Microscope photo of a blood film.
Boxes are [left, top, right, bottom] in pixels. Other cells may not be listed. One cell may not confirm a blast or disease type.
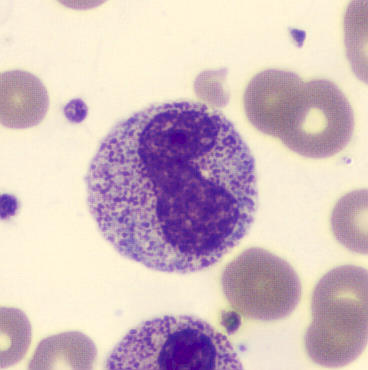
Metamyelocyte: [82, 98, 261, 276]